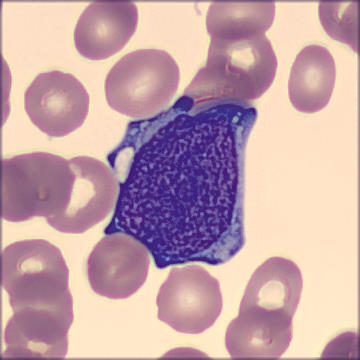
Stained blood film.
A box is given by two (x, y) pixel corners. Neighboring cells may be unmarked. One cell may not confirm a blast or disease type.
(105, 69)-(259, 270): lymphoblast